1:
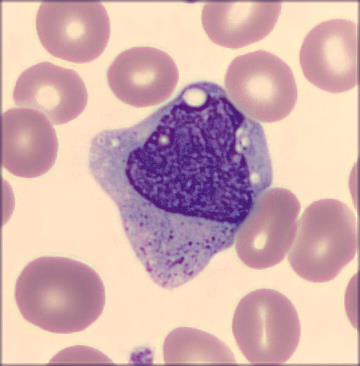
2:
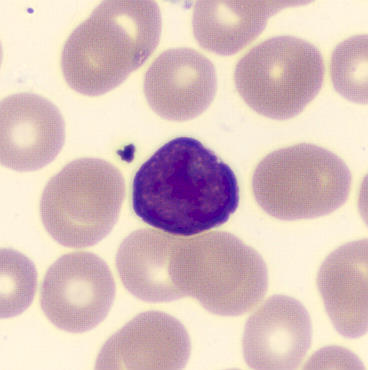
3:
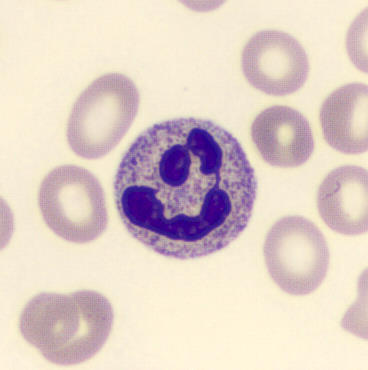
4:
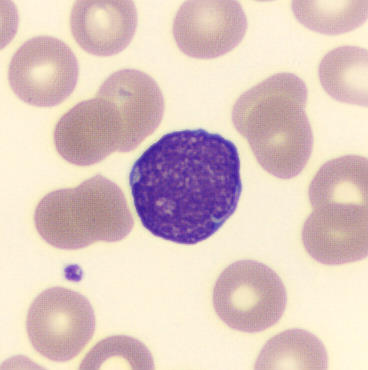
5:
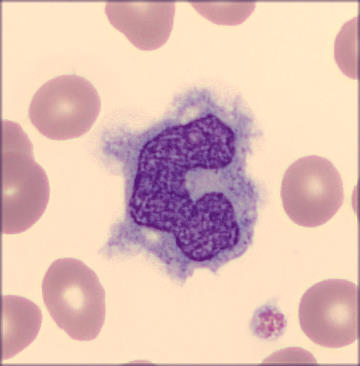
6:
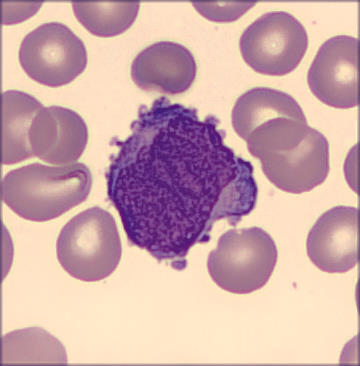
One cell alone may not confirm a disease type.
Stained blood films; one typed cell per picture, not always from one patient.
1: monocyte
2: follicular lymphoma cell
3: neutrophil
4: mantle cell lymphoma cell
5: monocyte
6: acute promyelocytic leukemia (AML-M3) cell